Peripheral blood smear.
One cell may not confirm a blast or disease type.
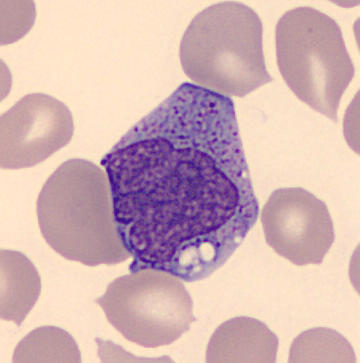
Monocyte.